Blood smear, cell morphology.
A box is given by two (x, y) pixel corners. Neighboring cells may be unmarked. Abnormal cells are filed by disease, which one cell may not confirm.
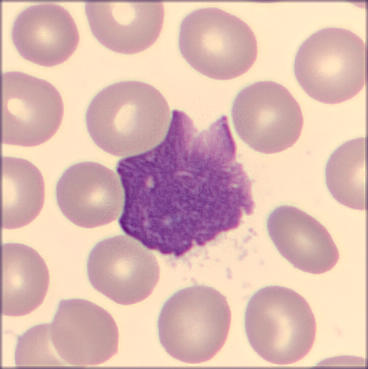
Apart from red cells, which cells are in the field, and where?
Lysed cell: (112, 112)-(252, 260)